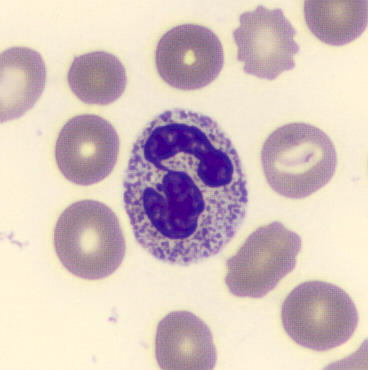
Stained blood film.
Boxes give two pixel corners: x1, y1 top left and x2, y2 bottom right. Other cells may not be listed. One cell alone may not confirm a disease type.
x1=120 y1=107 x2=252 y2=267: neutrophil